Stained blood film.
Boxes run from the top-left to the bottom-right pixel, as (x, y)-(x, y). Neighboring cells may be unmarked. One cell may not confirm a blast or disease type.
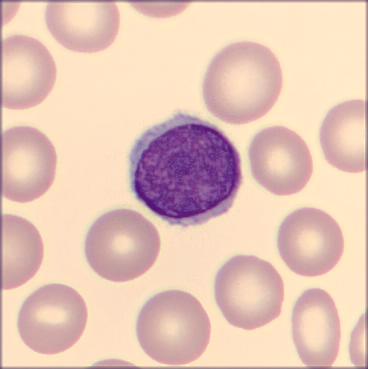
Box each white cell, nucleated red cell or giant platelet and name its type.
Marginal zone lymphoma cell: (127, 111)-(242, 227)